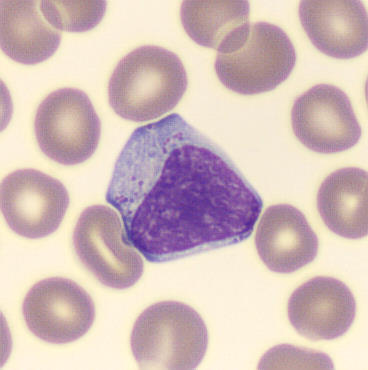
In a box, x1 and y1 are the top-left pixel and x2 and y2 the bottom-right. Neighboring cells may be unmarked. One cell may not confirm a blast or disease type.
Peripheral blood smear.
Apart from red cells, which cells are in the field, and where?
Large granular lymphocyte: x1=102 y1=112 x2=263 y2=266